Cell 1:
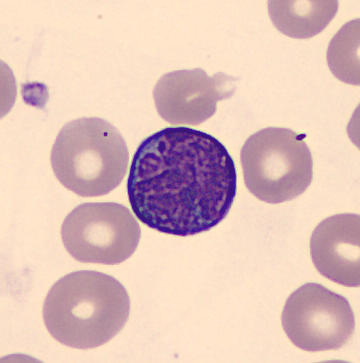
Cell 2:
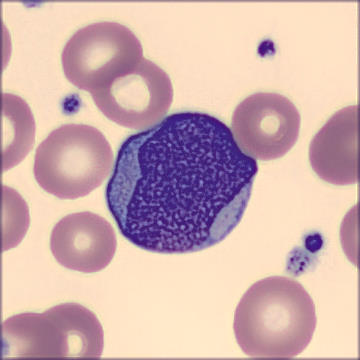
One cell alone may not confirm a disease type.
Cells from blood smears; they may come from different patients.
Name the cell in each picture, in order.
Cell 1: lymphoblast
Cell 2: myeloblast